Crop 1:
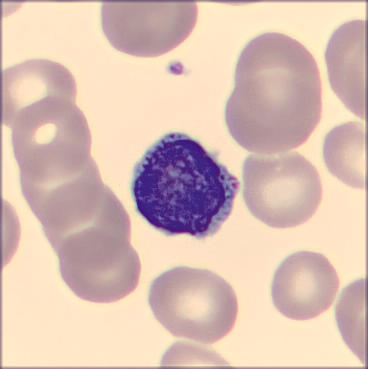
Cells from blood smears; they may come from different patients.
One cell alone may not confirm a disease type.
Large granular lymphocyte.
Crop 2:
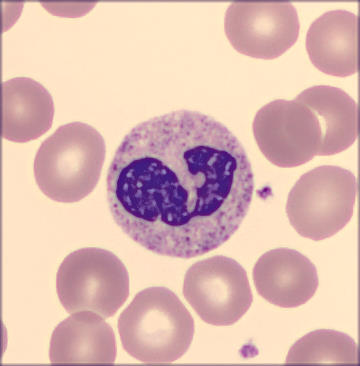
Neutrophil.